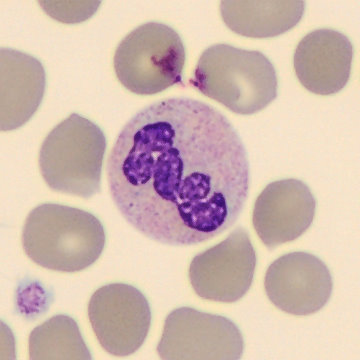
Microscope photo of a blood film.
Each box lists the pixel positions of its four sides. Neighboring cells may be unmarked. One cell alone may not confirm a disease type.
Neutrophil: left=103, top=95, right=252, bottom=249